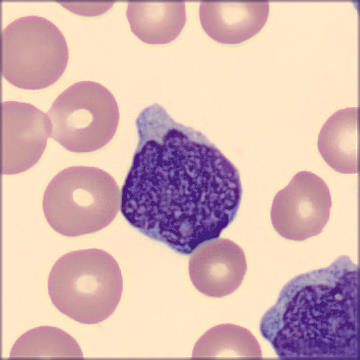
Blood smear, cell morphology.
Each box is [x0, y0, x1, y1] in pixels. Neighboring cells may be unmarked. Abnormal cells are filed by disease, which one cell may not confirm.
Undifferentiated blast: [120, 106, 244, 256]
Undifferentiated blast: [264, 249, 360, 348]